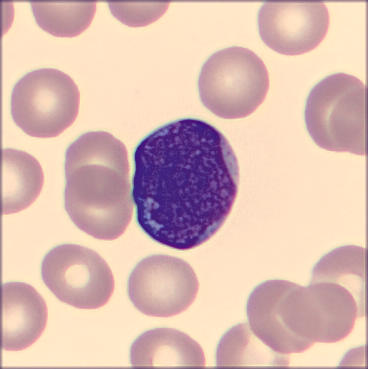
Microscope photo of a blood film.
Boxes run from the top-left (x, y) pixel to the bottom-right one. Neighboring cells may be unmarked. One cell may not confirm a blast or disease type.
Lymphoblast: (130, 115) to (240, 250)